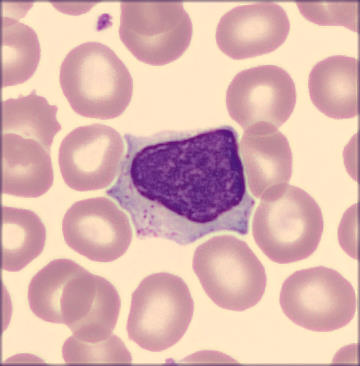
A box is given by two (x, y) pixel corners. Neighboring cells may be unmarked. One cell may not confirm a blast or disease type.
Blood smear, cell morphology.
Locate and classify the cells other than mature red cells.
Large granular lymphocyte: (116, 123)-(253, 247)